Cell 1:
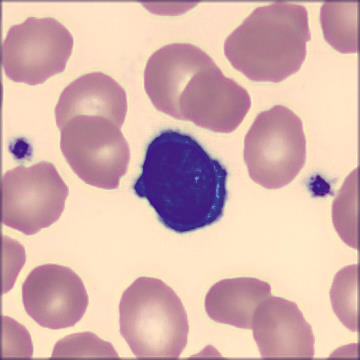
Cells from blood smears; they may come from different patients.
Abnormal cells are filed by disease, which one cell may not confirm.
Chronic lymphocytic leukemia cell.
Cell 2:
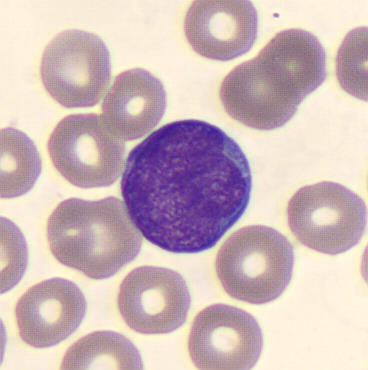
Undifferentiated blast.
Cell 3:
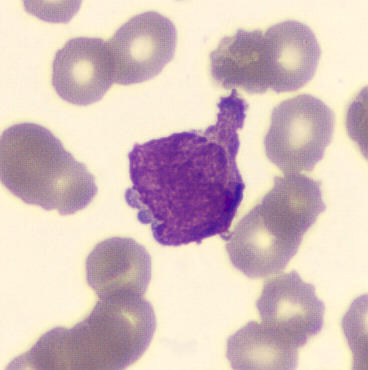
Acute promyelocytic leukemia (AML-M3) cell.
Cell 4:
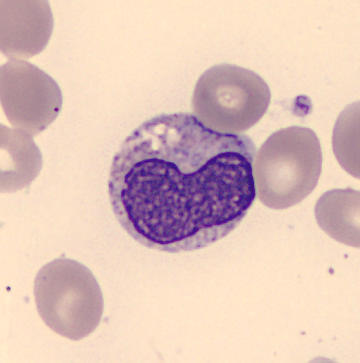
Metamyelocyte.
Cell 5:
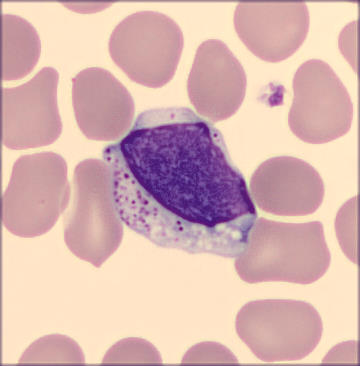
Large granular lymphocyte.
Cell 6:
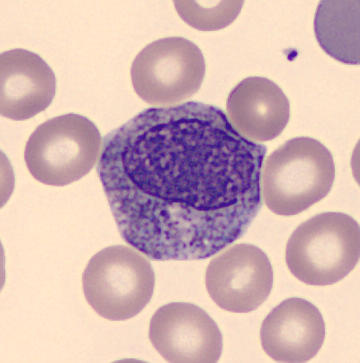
Myelocyte.